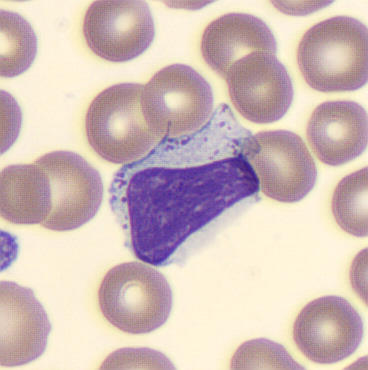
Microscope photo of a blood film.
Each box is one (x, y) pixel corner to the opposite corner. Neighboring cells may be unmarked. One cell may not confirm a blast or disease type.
(105, 109) to (264, 271): large granular lymphocyte